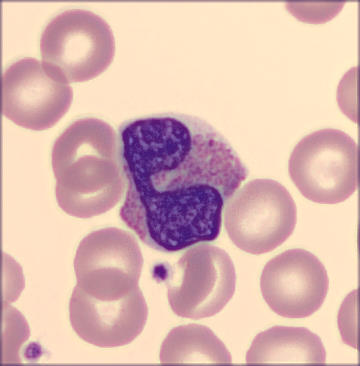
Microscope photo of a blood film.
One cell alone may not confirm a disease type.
Cell type: eosinophil.